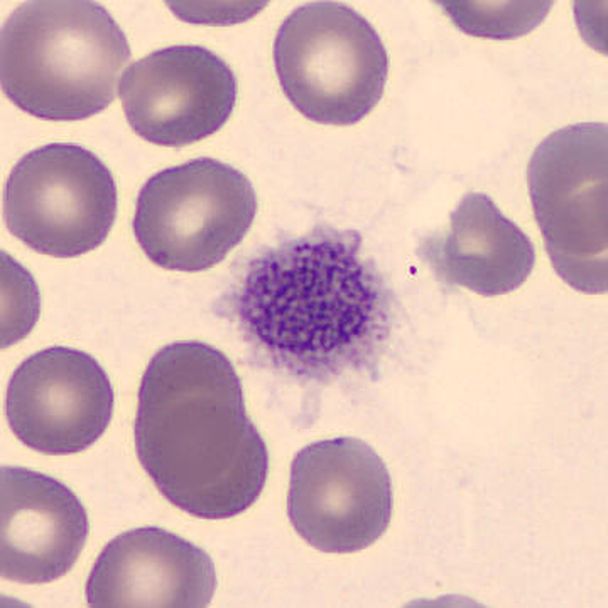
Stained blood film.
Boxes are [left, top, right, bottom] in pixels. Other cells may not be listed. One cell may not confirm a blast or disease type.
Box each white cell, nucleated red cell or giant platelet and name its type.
Giant platelet: [225, 221, 394, 385]